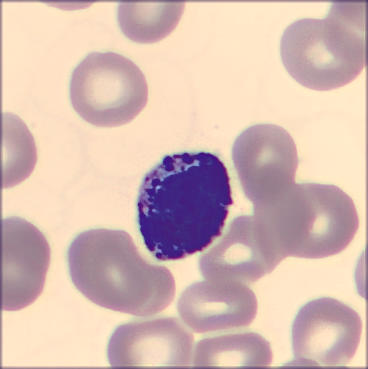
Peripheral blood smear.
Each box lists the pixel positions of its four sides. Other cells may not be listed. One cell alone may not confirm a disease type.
Basophil: left=134, top=147, right=232, bottom=260